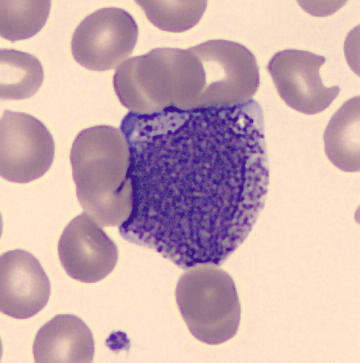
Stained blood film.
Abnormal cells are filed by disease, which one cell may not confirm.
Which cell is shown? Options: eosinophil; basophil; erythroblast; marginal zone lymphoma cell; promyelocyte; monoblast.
Promyelocyte.